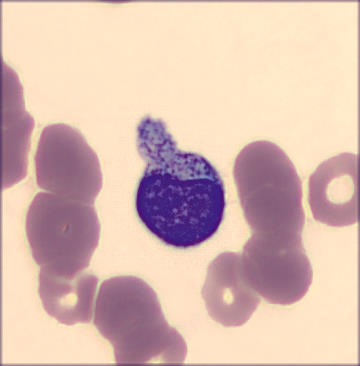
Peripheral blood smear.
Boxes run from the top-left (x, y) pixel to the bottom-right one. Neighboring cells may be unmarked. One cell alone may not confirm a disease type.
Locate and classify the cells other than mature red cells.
Large granular lymphocyte: (133, 150) to (227, 249)